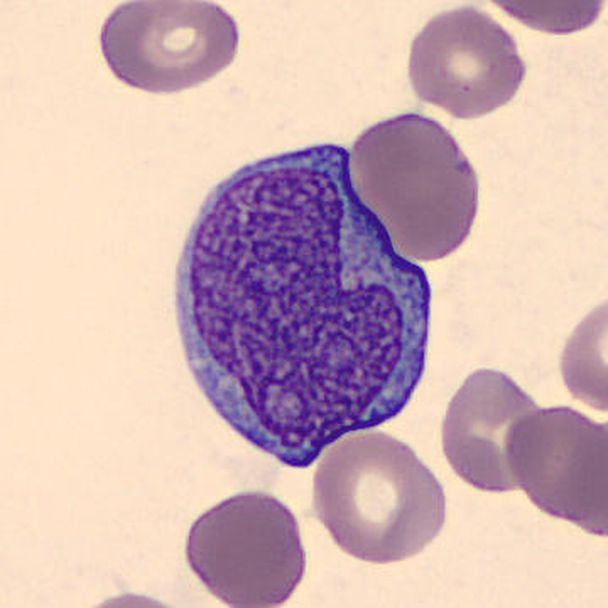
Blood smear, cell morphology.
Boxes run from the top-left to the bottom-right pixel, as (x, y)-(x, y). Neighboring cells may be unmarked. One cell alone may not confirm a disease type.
(169, 139)-(430, 474): myeloblast